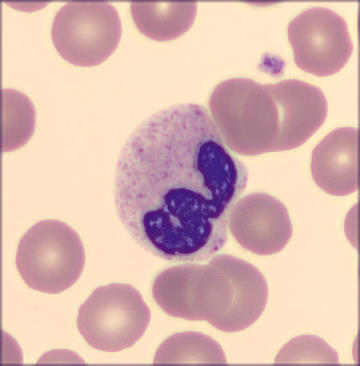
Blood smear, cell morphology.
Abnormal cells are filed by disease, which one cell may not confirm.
Cell type: neutrophil.